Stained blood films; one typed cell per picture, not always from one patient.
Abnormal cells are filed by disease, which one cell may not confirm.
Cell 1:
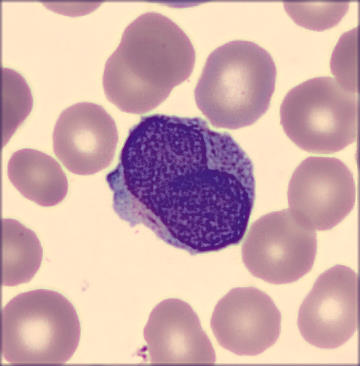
Acute promyelocytic leukemia (AML-M3) cell.
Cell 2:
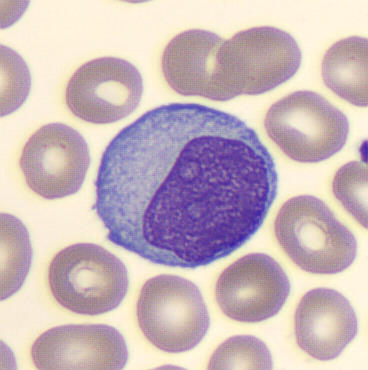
Hyperbasophilic/activated lymphocyte.
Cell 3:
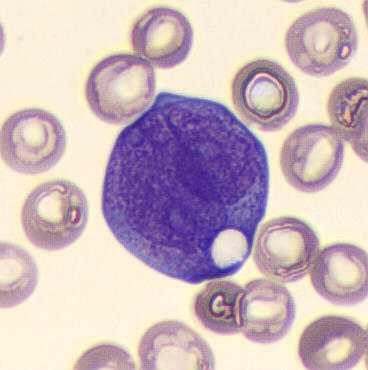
Acute promyelocytic leukemia (AML-M3) cell.
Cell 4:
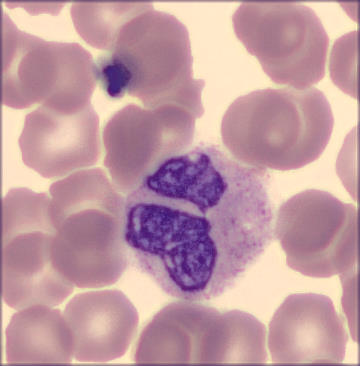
Neutrophil.
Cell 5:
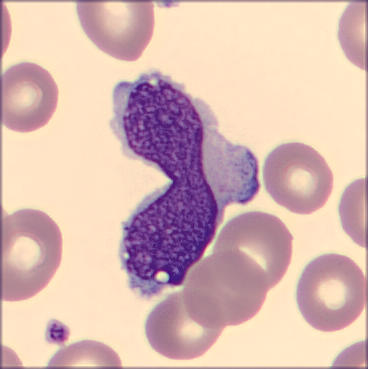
Myeloblast.
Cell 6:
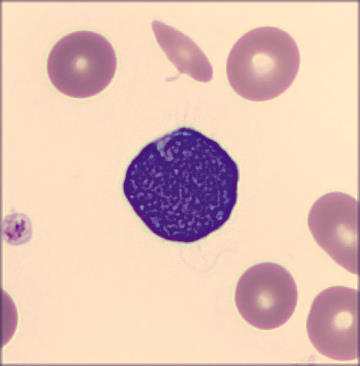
Lymphoblast.